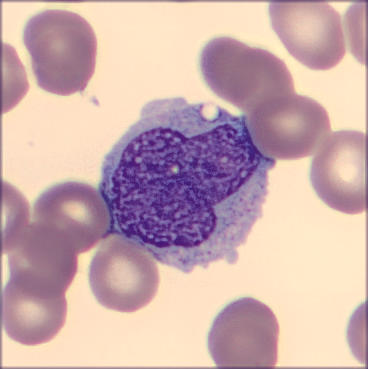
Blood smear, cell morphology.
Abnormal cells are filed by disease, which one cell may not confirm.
Cell type: monocyte.